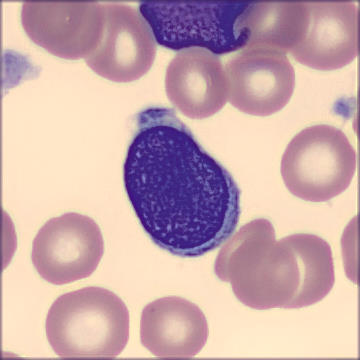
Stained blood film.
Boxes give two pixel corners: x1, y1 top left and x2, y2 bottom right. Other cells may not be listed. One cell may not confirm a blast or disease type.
x1=122 y1=106 x2=242 y2=259: lymphocyte